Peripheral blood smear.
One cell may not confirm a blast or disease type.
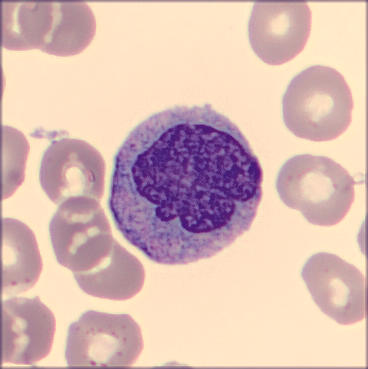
Cell type: monocyte.